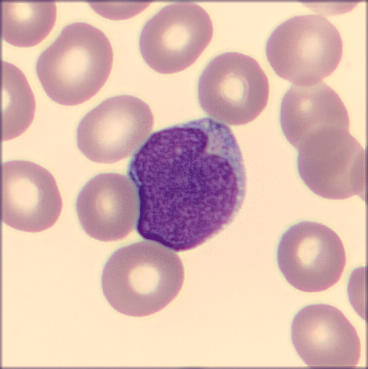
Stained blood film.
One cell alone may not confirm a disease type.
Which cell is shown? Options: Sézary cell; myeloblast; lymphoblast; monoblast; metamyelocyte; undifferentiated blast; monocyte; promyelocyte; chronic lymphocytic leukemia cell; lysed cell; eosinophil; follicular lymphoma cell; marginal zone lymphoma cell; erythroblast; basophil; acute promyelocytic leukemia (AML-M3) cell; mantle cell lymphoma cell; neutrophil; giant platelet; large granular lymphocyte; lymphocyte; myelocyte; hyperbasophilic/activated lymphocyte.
Undifferentiated blast.